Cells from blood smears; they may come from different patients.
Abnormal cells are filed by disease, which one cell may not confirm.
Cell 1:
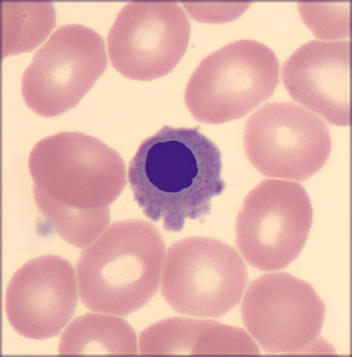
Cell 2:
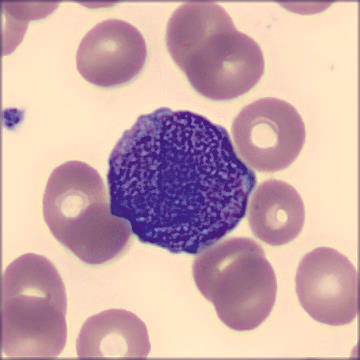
Cell 1: erythroblast
Cell 2: acute promyelocytic leukemia (AML-M3) cell